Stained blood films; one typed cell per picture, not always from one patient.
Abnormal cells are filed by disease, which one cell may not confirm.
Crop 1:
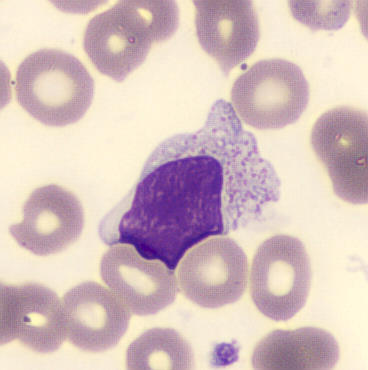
Large granular lymphocyte.
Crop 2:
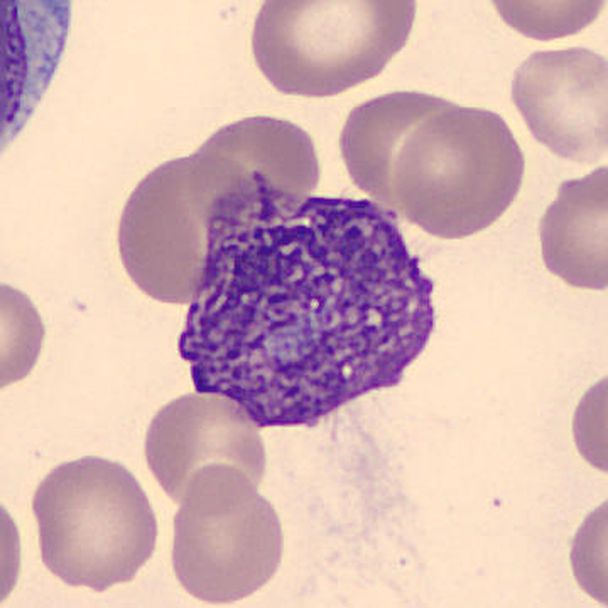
Lysed cell.
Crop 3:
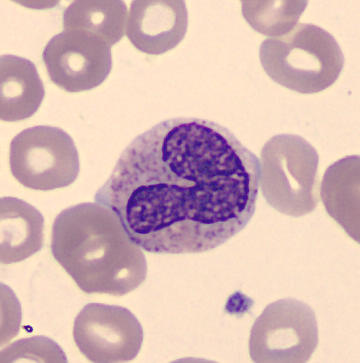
Metamyelocyte.
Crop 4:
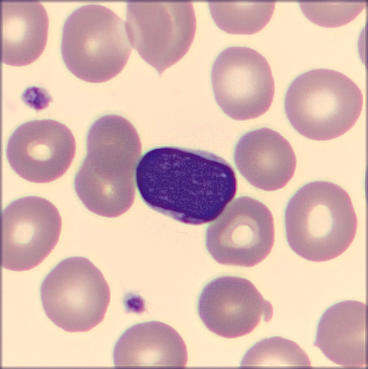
Follicular lymphoma cell.
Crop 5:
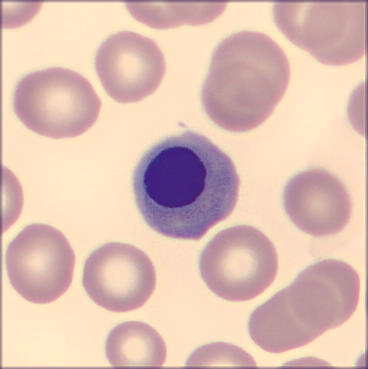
Erythroblast.
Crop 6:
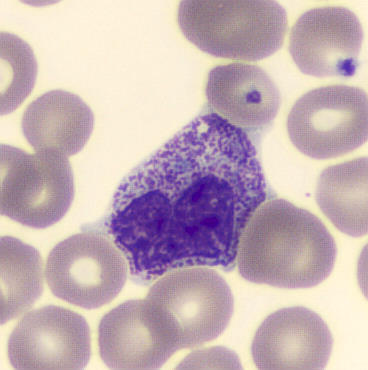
Metamyelocyte.